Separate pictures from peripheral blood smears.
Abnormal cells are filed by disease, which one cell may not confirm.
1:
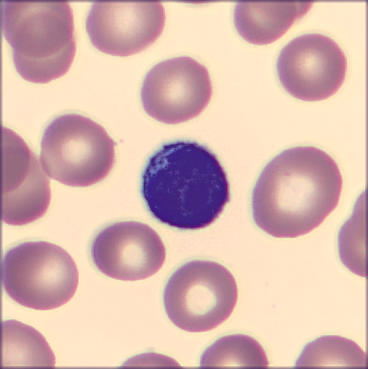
Lymphocyte.
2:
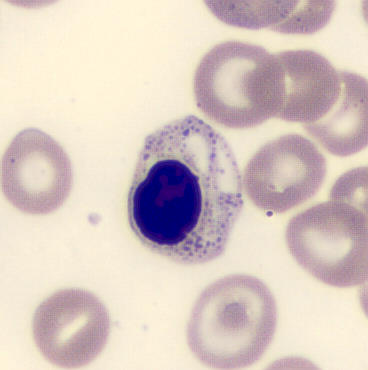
Erythroblast.
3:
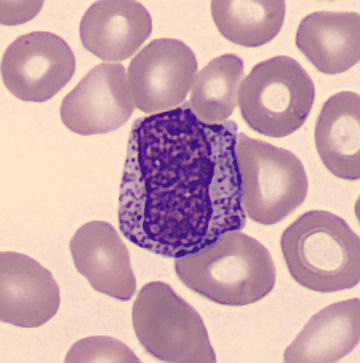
Myelocyte.
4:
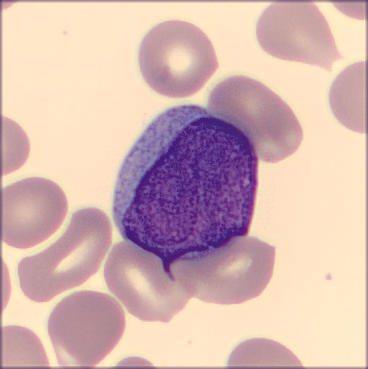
Myeloblast.
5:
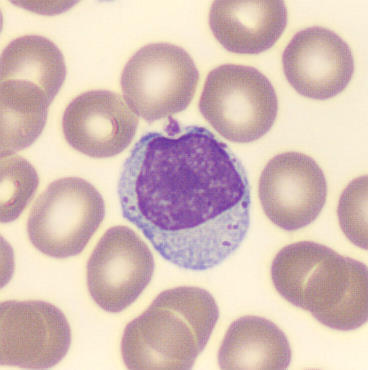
Large granular lymphocyte.
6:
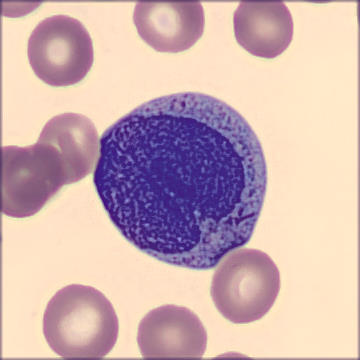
Acute promyelocytic leukemia (AML-M3) cell.
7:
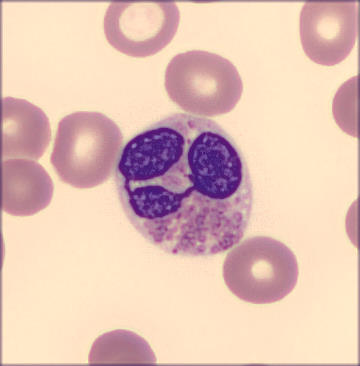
Eosinophil.
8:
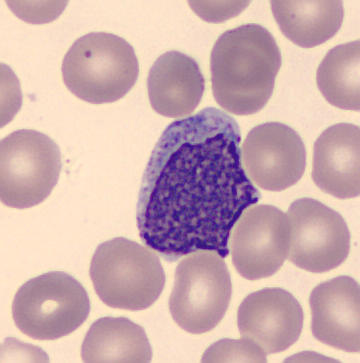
Myelocyte.